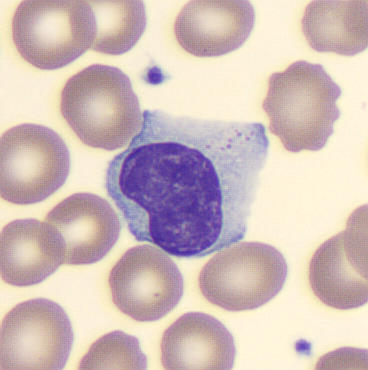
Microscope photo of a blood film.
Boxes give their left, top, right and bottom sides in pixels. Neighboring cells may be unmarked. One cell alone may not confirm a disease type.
Large granular lymphocyte: left=103, top=107, right=270, bottom=260